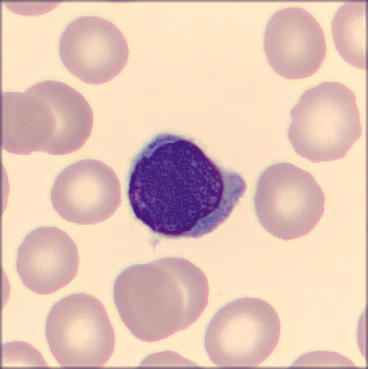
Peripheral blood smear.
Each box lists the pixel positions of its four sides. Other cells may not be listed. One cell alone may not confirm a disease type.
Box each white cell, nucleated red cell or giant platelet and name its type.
Sézary cell: left=126, top=131, right=244, bottom=240